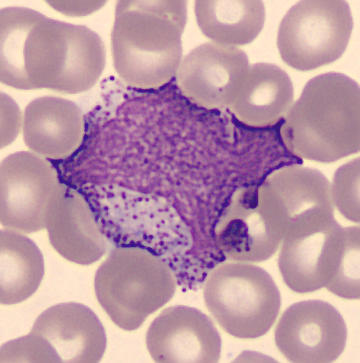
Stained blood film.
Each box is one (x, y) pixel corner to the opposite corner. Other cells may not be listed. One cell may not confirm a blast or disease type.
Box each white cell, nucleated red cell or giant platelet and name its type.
Promyelocyte: (53, 76) to (301, 291)